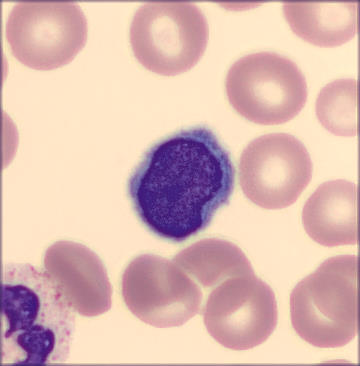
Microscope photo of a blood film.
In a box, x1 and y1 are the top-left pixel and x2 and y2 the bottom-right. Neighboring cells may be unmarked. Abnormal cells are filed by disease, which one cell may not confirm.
x1=127 y1=124 x2=235 y2=240: lymphocyte